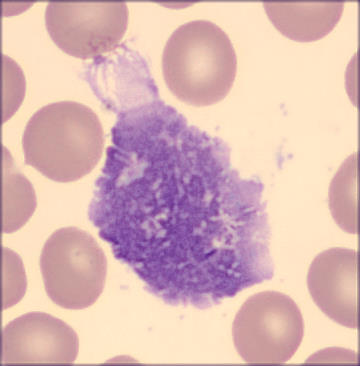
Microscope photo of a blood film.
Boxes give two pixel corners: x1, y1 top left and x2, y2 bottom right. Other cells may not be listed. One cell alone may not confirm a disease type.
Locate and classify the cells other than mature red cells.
Lysed cell: x1=86 y1=101 x2=270 y2=311